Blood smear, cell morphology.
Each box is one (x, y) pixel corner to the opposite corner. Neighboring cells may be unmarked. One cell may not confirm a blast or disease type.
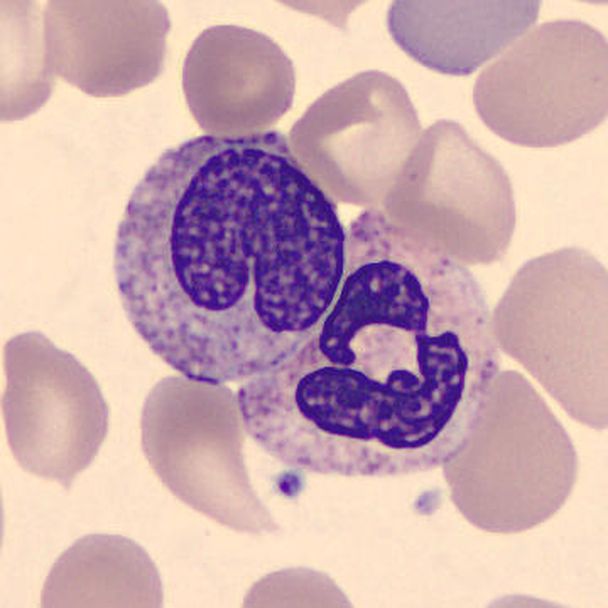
(109, 121) to (372, 419): metamyelocyte
(241, 210) to (497, 479): neutrophil